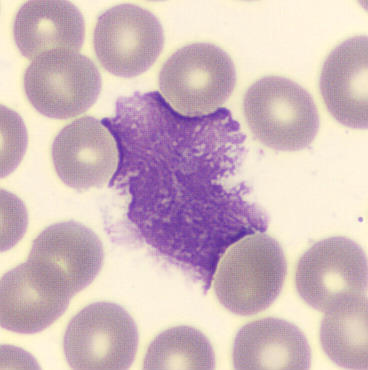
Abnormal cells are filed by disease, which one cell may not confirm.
Microscope photo of a blood film.
Lysed cell.